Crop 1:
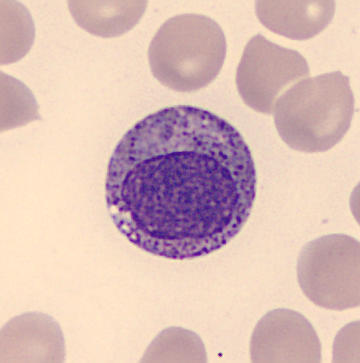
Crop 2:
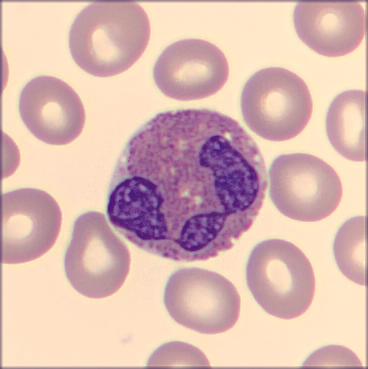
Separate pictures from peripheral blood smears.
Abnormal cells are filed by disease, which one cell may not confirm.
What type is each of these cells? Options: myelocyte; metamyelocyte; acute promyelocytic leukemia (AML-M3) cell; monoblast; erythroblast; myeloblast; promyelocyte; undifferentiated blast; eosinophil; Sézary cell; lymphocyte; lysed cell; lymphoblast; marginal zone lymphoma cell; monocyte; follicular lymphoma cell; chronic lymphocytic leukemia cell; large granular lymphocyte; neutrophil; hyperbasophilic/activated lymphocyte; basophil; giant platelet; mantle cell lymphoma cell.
Crop 1: myelocyte
Crop 2: eosinophil